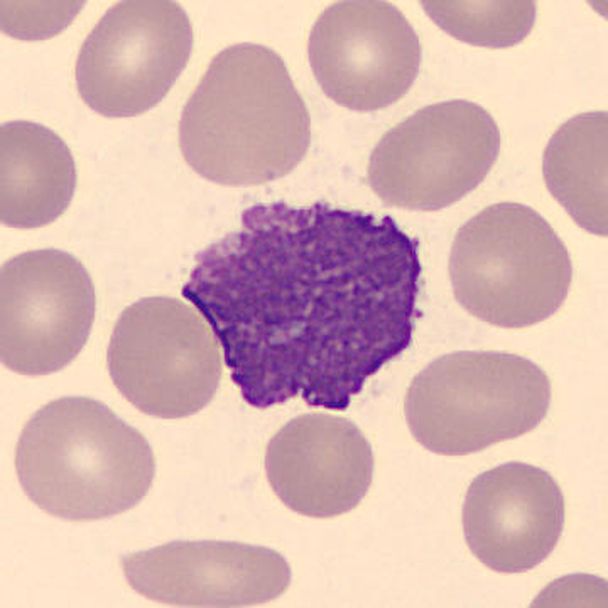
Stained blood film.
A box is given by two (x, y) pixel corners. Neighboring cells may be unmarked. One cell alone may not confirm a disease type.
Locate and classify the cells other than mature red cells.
Lysed cell: (181, 191)-(427, 412)